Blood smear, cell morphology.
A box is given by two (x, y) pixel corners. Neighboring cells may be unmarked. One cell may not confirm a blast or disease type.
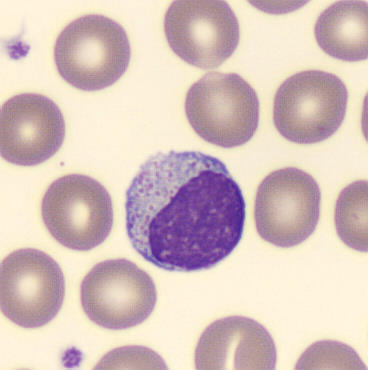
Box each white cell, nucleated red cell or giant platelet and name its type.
Large granular lymphocyte: (123, 145)-(247, 275)